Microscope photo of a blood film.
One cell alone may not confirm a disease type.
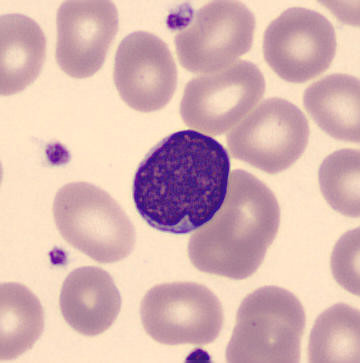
The cell is a chronic lymphocytic leukemia cell.